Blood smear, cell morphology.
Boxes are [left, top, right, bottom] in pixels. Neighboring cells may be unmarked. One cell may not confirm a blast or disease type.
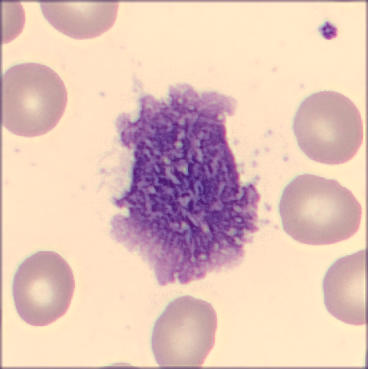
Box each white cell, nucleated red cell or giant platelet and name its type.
Lysed cell: [104, 79, 259, 290]